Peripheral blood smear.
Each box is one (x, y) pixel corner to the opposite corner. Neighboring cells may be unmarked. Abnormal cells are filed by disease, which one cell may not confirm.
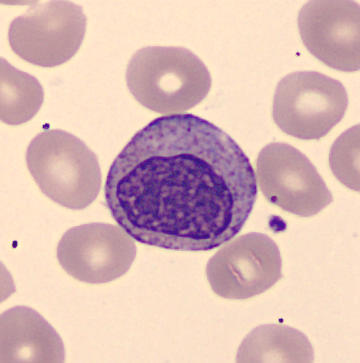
Myelocyte: (103, 112) to (257, 254)